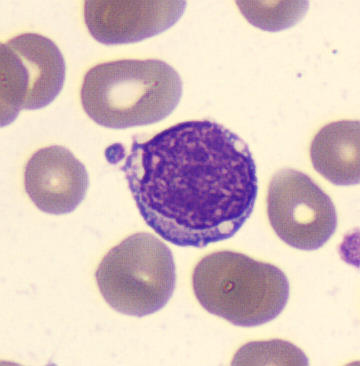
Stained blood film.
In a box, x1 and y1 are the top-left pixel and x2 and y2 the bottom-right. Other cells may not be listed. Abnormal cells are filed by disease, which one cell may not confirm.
x1=125 y1=117 x2=262 y2=249: lymphocyte